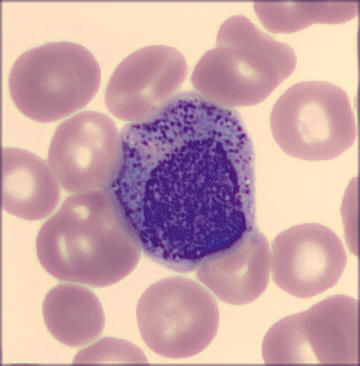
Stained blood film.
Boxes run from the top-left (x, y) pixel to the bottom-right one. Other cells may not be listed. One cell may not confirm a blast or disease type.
(108, 95) to (258, 273): myelocyte